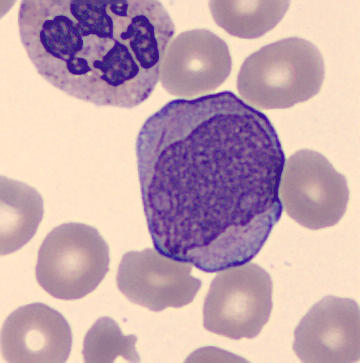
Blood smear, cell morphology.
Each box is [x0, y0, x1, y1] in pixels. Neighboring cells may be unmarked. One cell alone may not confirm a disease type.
Acute promyelocytic leukemia (AML-M3) cell: [131, 89, 287, 273]